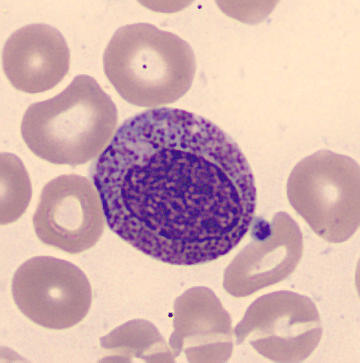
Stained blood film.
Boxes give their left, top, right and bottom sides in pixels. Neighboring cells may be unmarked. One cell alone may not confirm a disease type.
left=91, top=104, right=257, bottom=268: promyelocyte